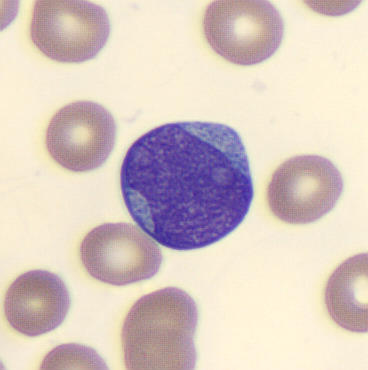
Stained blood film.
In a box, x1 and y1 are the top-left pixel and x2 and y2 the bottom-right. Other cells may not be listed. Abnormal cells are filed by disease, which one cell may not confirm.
x1=117 y1=116 x2=259 y2=253: myeloblast